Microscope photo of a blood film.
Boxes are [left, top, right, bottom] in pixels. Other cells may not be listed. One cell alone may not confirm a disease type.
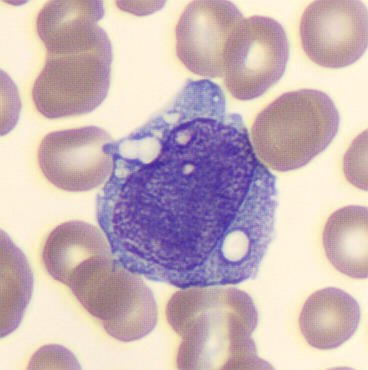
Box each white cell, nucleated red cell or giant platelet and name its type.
Monoblast: [94, 70, 282, 291]